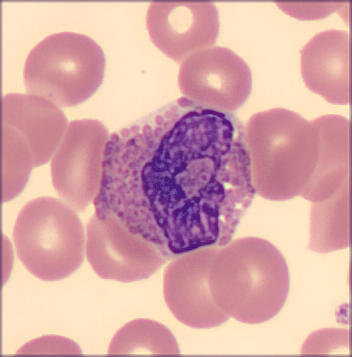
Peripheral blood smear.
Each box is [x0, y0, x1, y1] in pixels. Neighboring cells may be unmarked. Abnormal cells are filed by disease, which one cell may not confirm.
[94, 94, 254, 260]: eosinophil